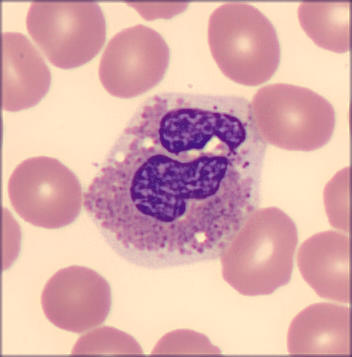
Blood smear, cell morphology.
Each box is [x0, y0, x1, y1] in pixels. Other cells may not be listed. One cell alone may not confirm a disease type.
[84, 88, 262, 273]: eosinophil